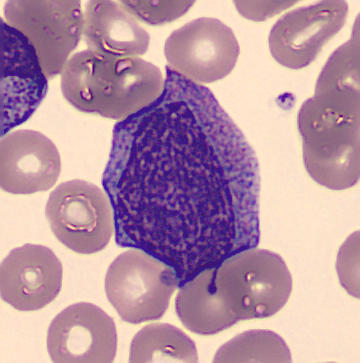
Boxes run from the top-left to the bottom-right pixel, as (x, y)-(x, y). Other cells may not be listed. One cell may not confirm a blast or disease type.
Microscope photo of a blood film.
Promyelocyte: (98, 66)-(261, 282)